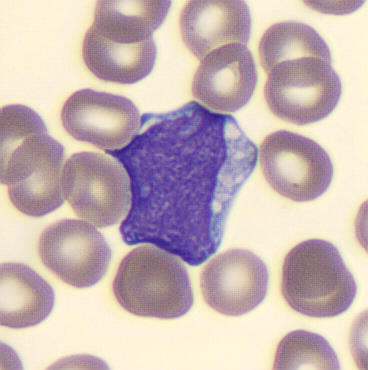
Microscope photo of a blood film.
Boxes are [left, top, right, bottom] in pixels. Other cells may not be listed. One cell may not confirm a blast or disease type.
[113, 97, 260, 269]: myeloblast